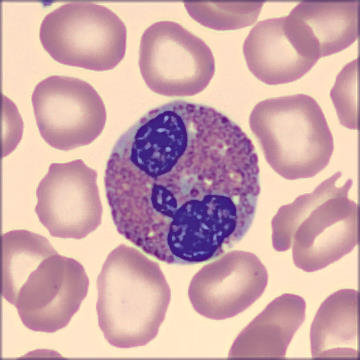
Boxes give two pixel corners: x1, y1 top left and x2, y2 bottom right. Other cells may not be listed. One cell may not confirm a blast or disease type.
Peripheral blood smear.
Eosinophil: x1=102 y1=99 x2=261 y2=267